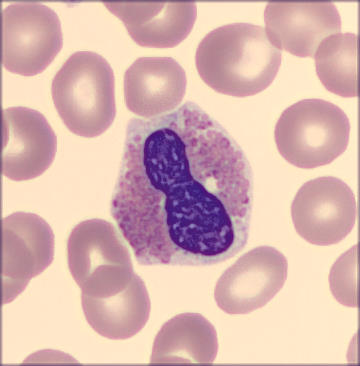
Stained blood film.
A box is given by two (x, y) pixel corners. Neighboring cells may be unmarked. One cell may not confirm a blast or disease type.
Eosinophil: (110, 102)-(254, 268)